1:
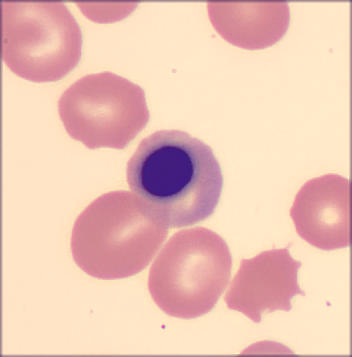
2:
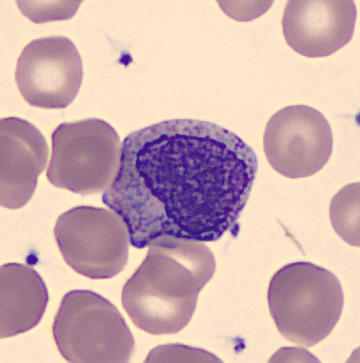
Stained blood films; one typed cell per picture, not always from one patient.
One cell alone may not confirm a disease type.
1: erythroblast
2: metamyelocyte